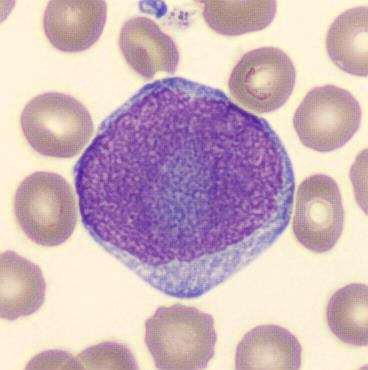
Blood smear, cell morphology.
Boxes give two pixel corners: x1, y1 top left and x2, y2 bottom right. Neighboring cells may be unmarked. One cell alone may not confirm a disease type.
Monoblast: x1=75 y1=71 x2=294 y2=301